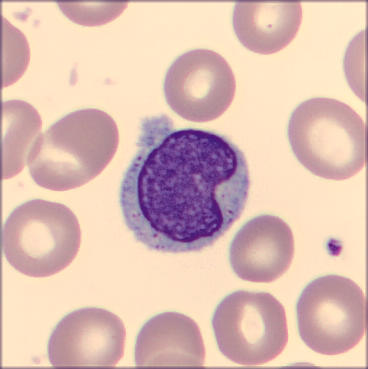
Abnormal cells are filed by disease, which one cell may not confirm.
Microscope photo of a blood film.
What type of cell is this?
This is a large granular lymphocyte.